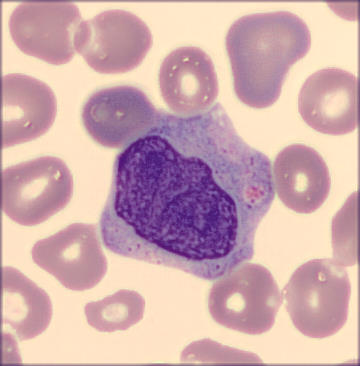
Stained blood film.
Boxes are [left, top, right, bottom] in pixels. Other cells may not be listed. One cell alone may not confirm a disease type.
Monocyte: [96, 105, 275, 281]